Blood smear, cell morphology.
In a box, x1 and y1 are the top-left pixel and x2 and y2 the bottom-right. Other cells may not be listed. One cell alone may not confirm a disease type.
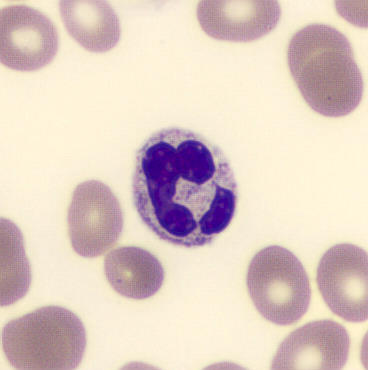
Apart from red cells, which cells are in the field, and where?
Neutrophil: x1=131 y1=123 x2=240 y2=250